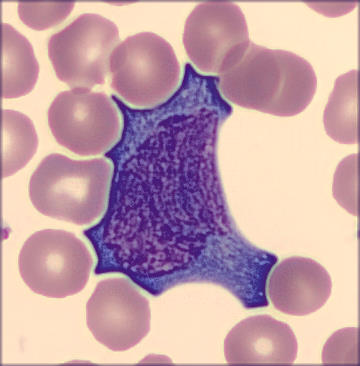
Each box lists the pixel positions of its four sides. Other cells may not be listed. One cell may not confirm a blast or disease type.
Peripheral blood smear.
left=83, top=64, right=270, bottom=305: hyperbasophilic/activated lymphocyte